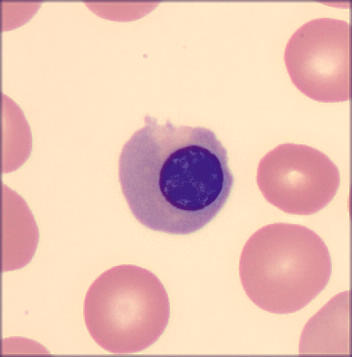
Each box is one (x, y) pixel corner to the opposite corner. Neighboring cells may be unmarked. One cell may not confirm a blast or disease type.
Blood smear, cell morphology.
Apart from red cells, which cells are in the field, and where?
Erythroblast: (119, 118) to (233, 234)